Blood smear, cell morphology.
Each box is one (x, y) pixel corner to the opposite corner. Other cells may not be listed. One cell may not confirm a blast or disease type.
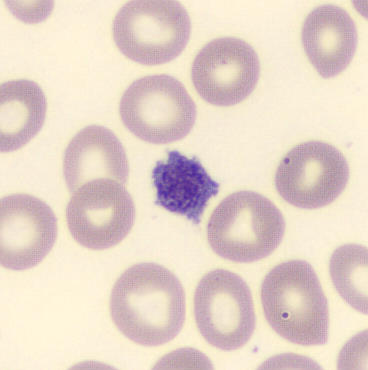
Giant platelet: (148, 150) to (221, 222)